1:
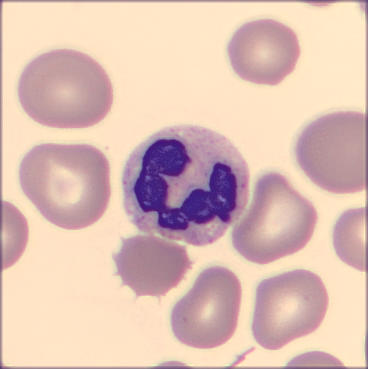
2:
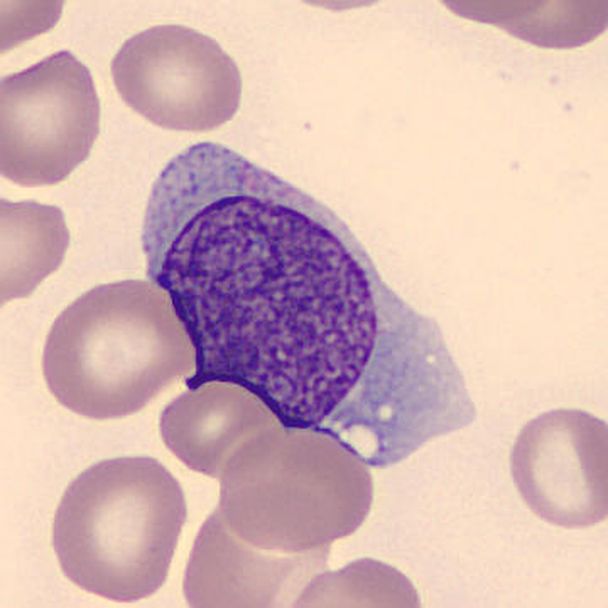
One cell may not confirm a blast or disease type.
Separate pictures from peripheral blood smears.
1: neutrophil
2: myeloblast